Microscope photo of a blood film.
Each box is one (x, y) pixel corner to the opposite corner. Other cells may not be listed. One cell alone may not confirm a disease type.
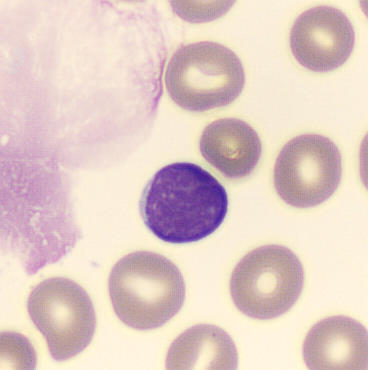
Follicular lymphoma cell: (136, 159) to (230, 246)